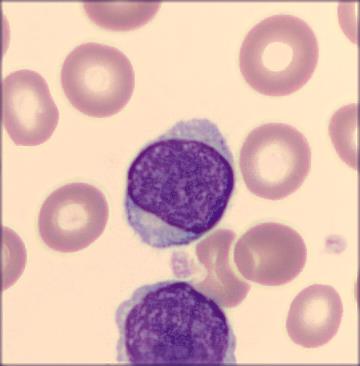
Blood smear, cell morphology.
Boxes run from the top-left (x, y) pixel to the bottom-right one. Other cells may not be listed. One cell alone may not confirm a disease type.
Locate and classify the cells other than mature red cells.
Chronic lymphocytic leukemia cell: (113, 279) to (238, 364)
Chronic lymphocytic leukemia cell: (122, 117) to (237, 249)